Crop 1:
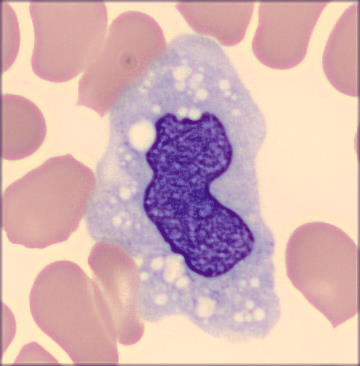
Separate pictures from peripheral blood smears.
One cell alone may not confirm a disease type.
Monocyte.
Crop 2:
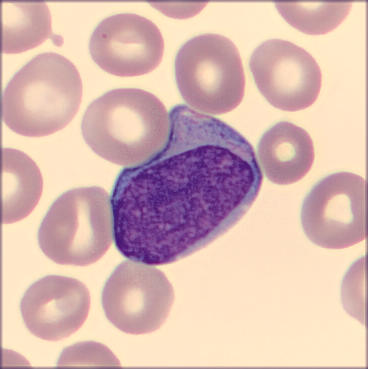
Myeloblast.
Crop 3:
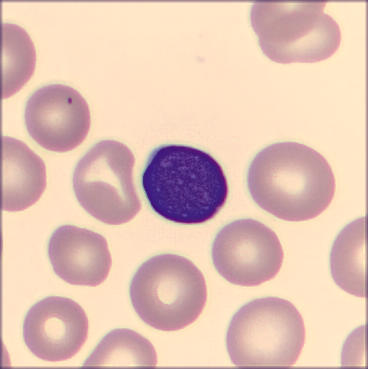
Follicular lymphoma cell.